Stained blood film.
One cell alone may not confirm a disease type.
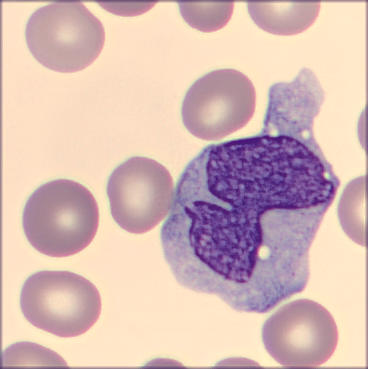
Cell type: monocyte.